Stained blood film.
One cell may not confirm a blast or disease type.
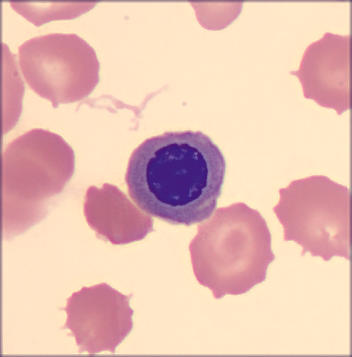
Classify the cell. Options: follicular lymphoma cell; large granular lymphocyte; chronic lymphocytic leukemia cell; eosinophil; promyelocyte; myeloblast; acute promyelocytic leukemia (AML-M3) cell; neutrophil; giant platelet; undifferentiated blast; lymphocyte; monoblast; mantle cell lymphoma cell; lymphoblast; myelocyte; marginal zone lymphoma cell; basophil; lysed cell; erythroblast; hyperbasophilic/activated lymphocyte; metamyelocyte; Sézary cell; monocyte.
Erythroblast.